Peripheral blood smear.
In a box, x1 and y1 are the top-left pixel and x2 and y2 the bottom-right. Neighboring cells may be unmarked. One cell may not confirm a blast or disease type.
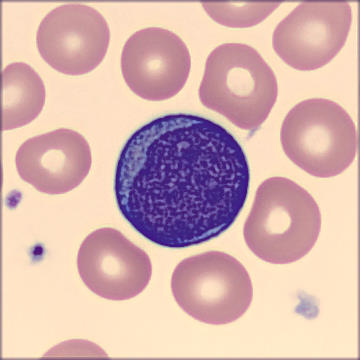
Myeloblast: x1=112 y1=111 x2=252 y2=251